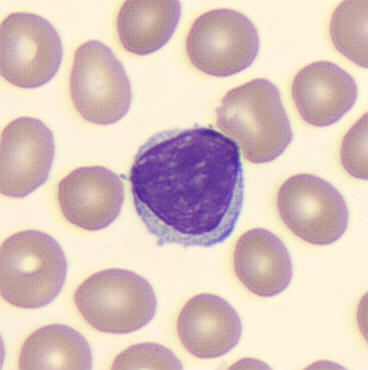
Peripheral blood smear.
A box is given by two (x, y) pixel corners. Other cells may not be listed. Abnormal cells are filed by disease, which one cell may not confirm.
Chronic lymphocytic leukemia cell: (128, 123)-(246, 249)